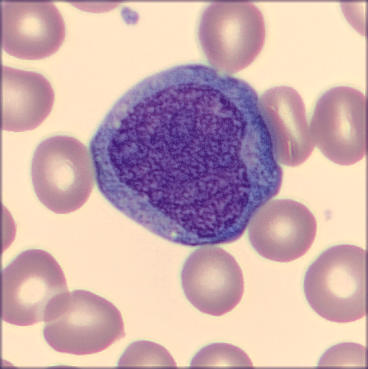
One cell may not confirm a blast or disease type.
Stained blood film.
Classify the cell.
Monoblast.